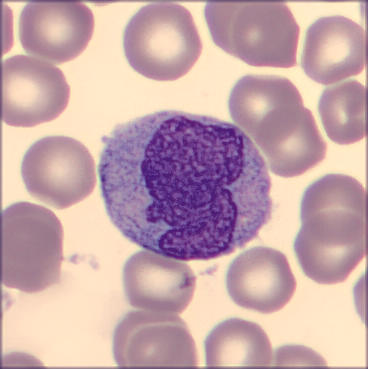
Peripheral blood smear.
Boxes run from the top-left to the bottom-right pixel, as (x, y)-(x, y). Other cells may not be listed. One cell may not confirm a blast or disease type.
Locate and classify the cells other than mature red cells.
Monocyte: (96, 105)-(269, 262)